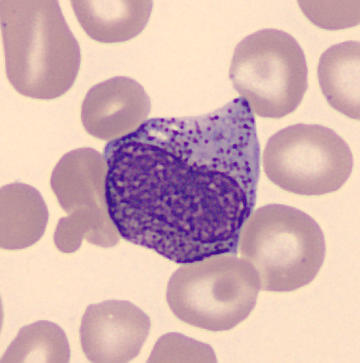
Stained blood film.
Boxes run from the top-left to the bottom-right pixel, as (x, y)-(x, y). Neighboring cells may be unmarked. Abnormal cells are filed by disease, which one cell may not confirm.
(91, 85)-(251, 249): promyelocyte